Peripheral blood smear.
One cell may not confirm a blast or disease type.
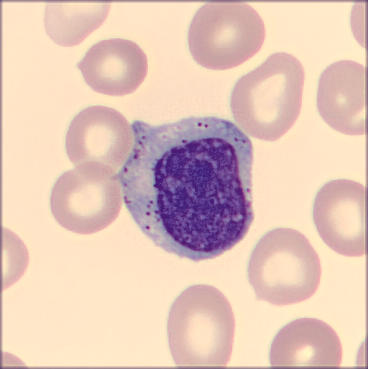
Classified as a large granular lymphocyte.